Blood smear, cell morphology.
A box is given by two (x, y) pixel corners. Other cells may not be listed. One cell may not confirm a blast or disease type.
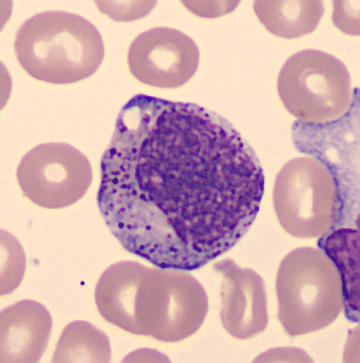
Promyelocyte: (92, 91)-(267, 273)